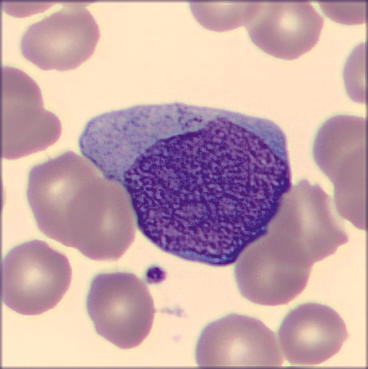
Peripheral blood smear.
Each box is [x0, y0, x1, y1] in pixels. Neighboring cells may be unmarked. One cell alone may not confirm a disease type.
Myeloblast: [79, 98, 289, 266]